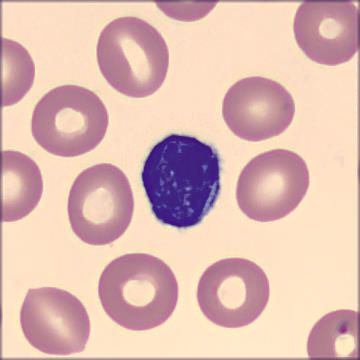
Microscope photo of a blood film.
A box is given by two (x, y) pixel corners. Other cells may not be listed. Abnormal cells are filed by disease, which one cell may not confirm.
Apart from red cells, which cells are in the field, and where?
Chronic lymphocytic leukemia cell: (140, 130)-(222, 229)